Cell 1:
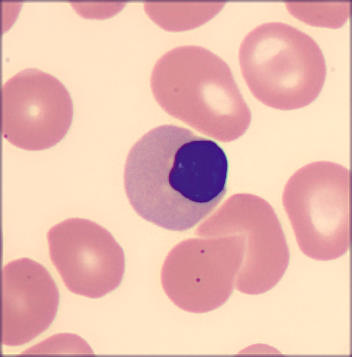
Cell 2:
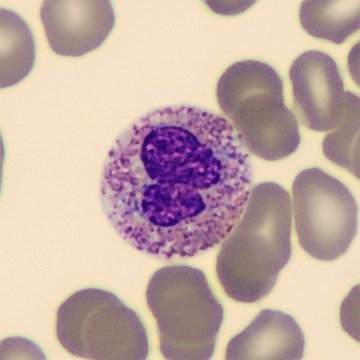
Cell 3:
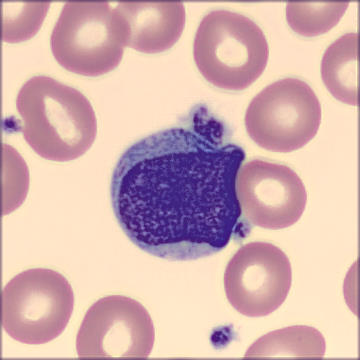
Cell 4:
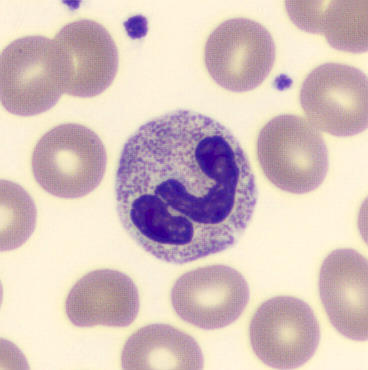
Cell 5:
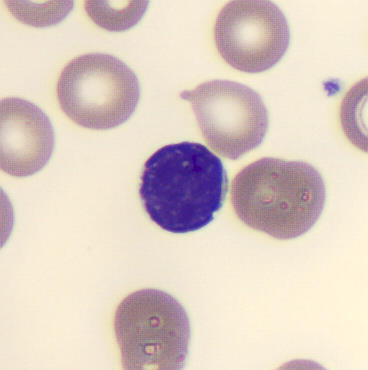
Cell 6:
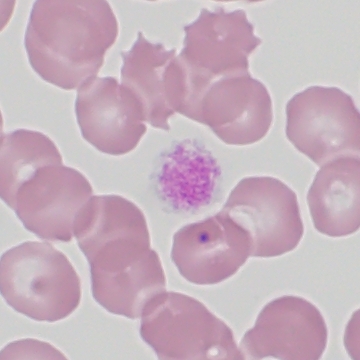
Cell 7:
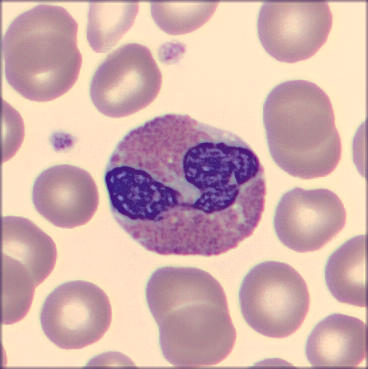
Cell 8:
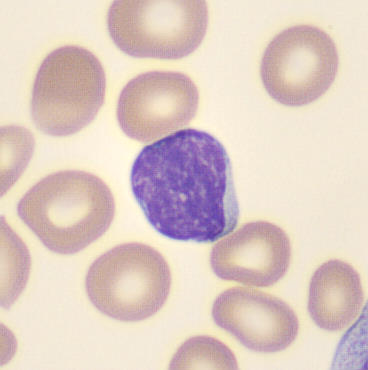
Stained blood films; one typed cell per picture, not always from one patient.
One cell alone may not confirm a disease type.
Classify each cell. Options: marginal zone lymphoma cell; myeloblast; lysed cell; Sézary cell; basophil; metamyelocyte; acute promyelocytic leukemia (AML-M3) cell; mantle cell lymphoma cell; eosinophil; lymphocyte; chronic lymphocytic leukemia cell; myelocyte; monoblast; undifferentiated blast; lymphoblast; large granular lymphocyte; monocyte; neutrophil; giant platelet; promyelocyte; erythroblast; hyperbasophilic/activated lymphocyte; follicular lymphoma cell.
Cell 1: erythroblast
Cell 2: neutrophil
Cell 3: myeloblast
Cell 4: neutrophil
Cell 5: lymphoblast
Cell 6: giant platelet
Cell 7: eosinophil
Cell 8: lymphocyte